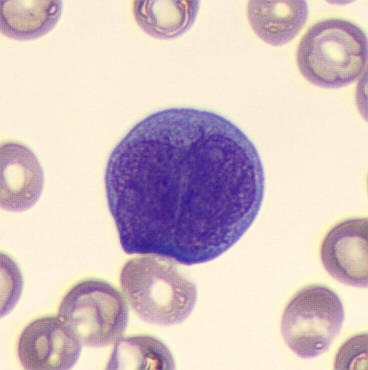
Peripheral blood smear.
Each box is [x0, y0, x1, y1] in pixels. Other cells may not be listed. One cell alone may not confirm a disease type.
Acute promyelocytic leukemia (AML-M3) cell: [99, 104, 270, 269]